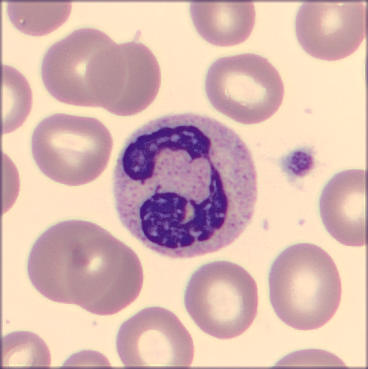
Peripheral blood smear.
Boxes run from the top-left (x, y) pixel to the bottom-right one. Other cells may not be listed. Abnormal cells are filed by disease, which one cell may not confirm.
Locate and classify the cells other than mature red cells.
Neutrophil: (111, 111) to (257, 261)